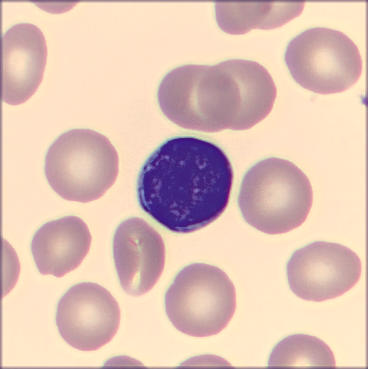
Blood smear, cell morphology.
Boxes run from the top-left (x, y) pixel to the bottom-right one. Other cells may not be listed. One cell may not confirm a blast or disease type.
(134, 133) to (233, 234): chronic lymphocytic leukemia cell